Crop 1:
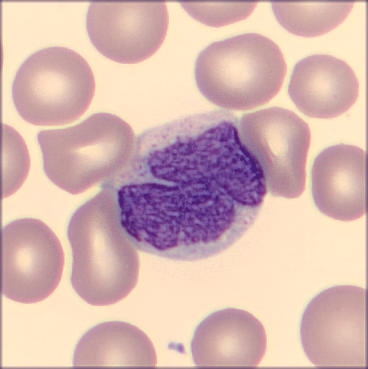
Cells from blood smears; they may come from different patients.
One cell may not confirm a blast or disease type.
Monocyte.
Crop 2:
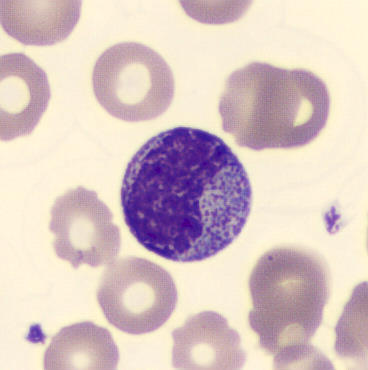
Metamyelocyte.
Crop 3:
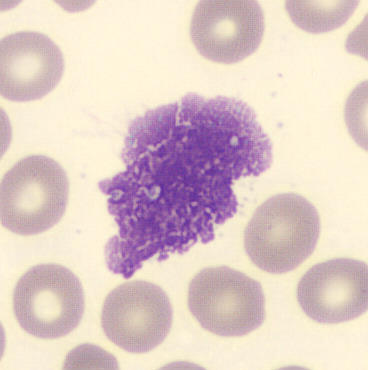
Lysed cell.